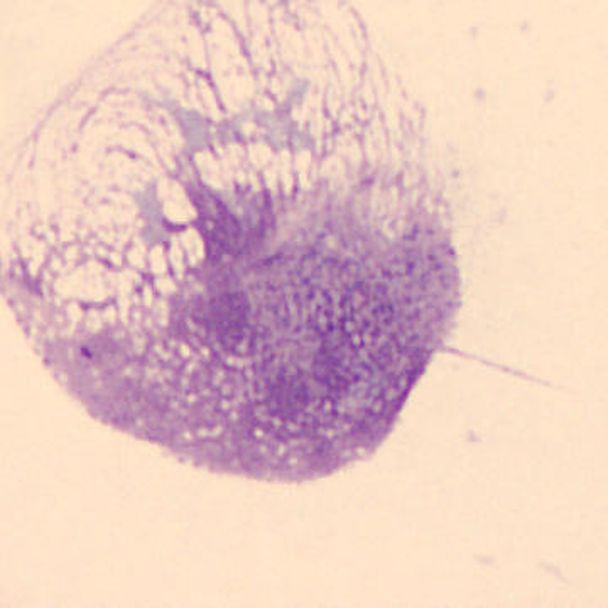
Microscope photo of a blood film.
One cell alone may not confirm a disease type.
Classified as a lysed cell.